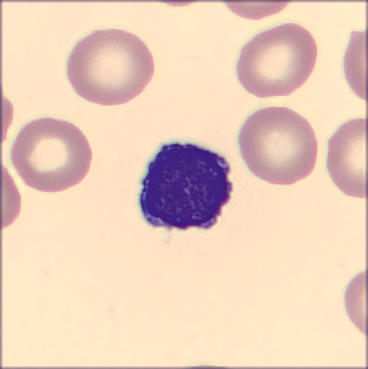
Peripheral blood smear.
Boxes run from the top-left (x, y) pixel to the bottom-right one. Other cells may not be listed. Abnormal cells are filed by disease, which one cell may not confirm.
(136, 137) to (232, 233): chronic lymphocytic leukemia cell